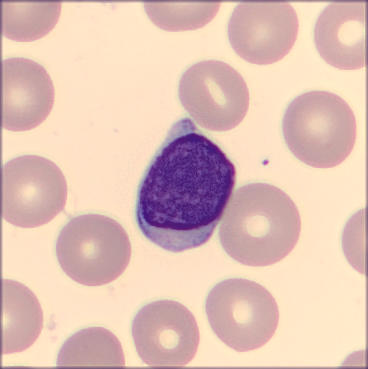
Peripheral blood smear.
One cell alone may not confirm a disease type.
Cell type: chronic lymphocytic leukemia cell.